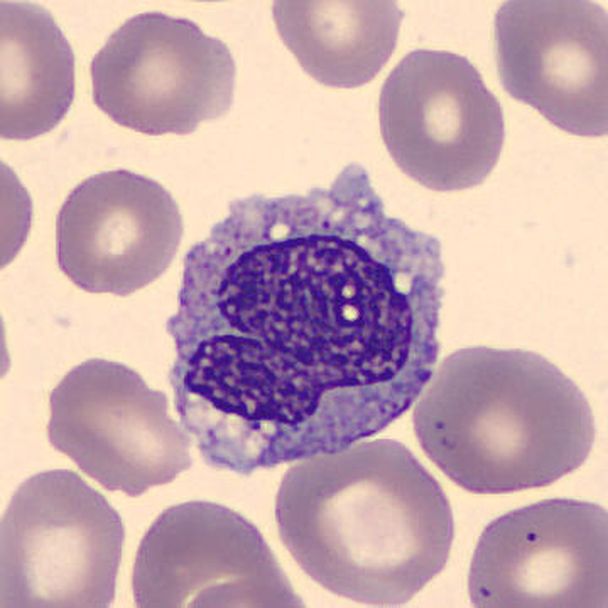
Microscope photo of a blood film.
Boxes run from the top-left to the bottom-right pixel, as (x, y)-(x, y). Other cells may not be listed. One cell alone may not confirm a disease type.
(165, 169)-(447, 476): monocyte